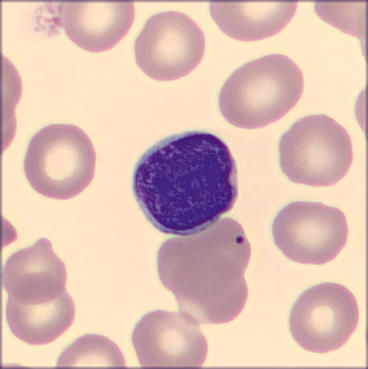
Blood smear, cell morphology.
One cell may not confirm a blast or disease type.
Chronic lymphocytic leukemia cell.